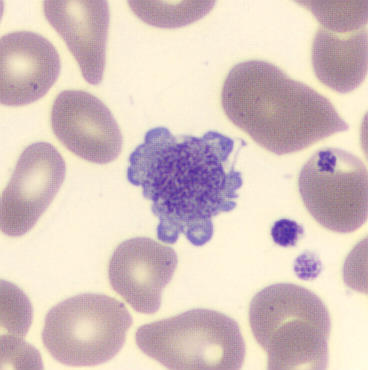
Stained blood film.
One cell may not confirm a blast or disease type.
Giant platelet.